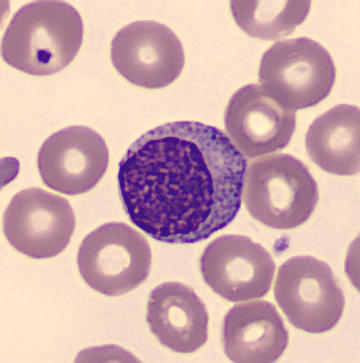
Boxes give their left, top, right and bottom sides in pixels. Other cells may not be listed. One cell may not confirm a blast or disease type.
Stained blood film.
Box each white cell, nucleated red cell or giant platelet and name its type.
Myelocyte: left=115, top=118, right=247, bottom=246